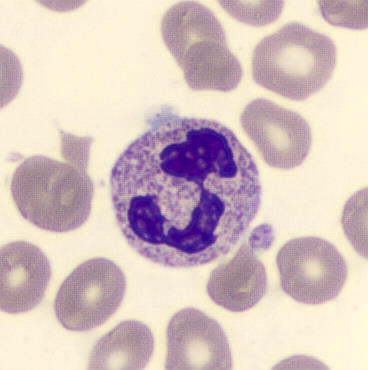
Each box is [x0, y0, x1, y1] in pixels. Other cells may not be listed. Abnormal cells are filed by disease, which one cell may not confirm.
Microscope photo of a blood film.
[107, 108, 263, 269]: neutrophil